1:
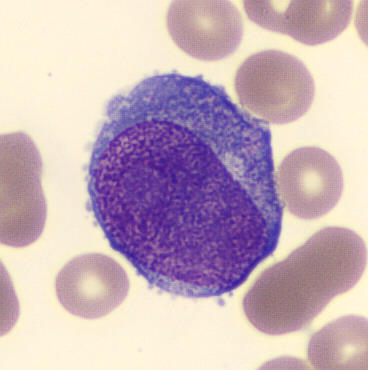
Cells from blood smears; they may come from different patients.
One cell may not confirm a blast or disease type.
Monoblast.
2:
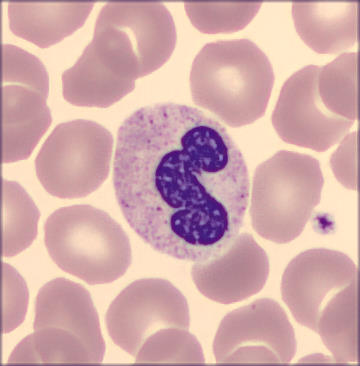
Neutrophil.
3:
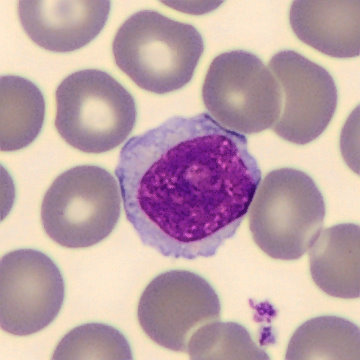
Hyperbasophilic/activated lymphocyte.
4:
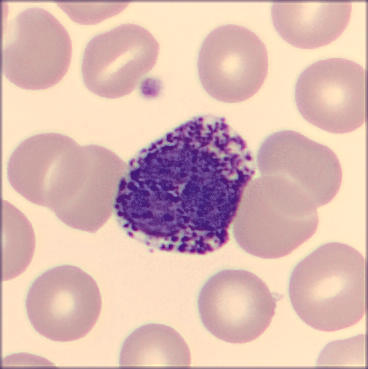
Basophil.